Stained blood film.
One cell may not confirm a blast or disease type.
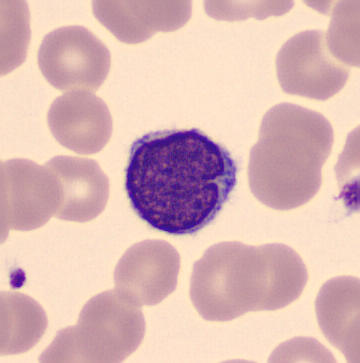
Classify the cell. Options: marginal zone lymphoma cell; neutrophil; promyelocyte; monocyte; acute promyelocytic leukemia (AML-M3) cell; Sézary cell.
Marginal zone lymphoma cell.